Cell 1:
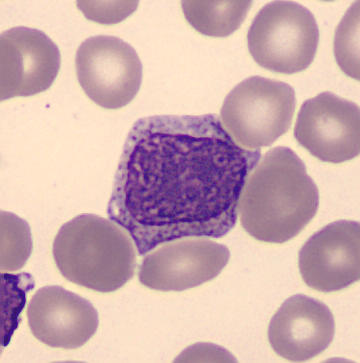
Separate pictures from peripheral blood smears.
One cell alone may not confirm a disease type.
Myelocyte.
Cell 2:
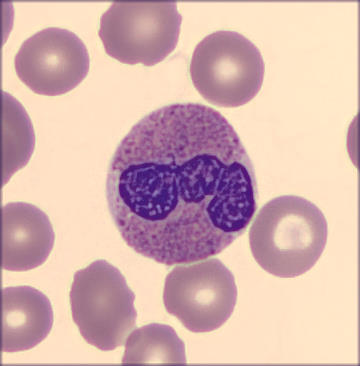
Eosinophil.
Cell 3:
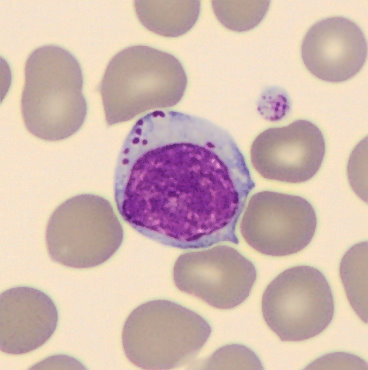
Chronic lymphocytic leukemia cell.
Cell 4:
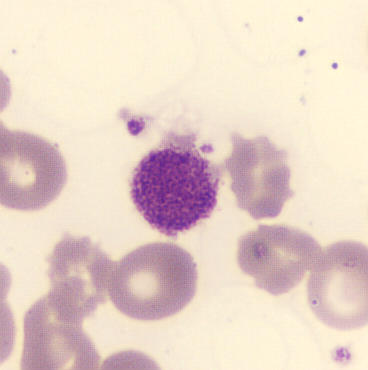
Giant platelet.